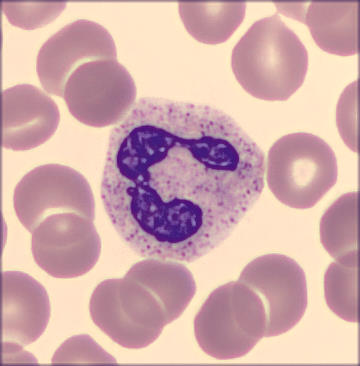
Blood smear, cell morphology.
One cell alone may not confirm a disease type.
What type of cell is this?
The cell is a neutrophil.